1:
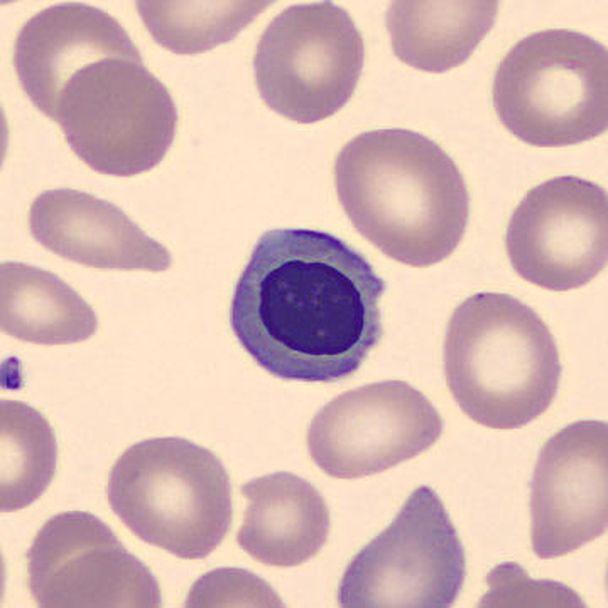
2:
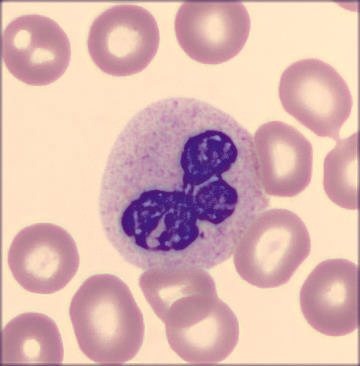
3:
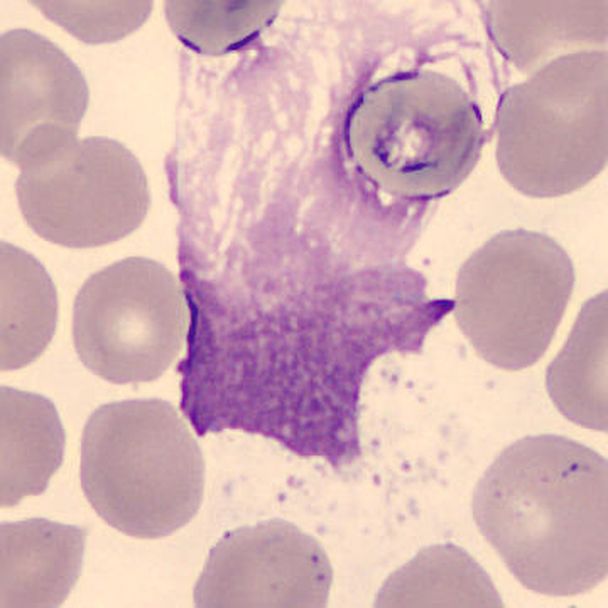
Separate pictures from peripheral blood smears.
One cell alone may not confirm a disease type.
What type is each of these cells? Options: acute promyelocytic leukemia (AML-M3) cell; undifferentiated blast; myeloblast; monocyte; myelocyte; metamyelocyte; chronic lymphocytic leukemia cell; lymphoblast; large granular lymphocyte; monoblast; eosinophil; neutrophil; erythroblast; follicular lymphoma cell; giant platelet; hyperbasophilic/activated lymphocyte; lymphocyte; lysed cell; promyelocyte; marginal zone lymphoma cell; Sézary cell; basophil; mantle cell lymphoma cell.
1: erythroblast
2: neutrophil
3: lysed cell